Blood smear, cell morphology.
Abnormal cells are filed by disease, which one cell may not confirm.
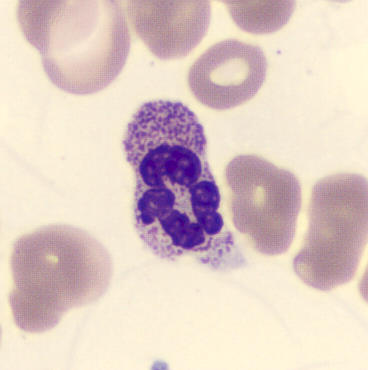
Neutrophil.